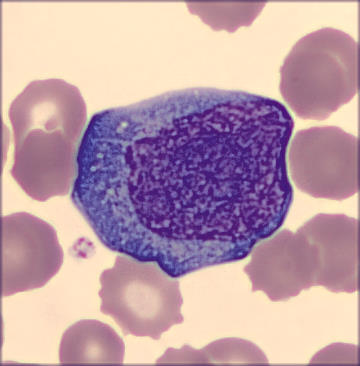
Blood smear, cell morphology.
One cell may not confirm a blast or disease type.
This is a hyperbasophilic/activated lymphocyte.